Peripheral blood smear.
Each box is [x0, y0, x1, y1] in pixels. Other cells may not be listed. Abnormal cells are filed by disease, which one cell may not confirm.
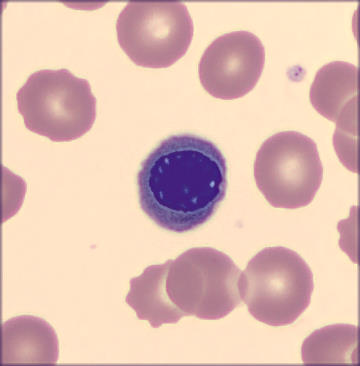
[137, 131, 228, 233]: erythroblast